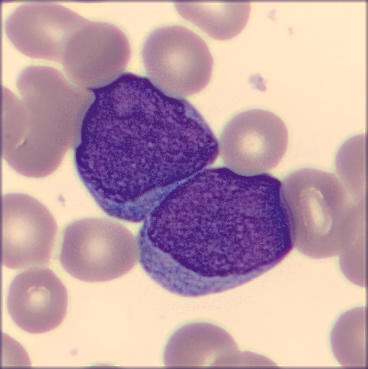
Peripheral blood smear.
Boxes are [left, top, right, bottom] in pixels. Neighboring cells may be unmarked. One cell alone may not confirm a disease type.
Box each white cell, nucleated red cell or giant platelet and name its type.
Myeloblast: [70, 71, 218, 222]
Myeloblast: [134, 163, 296, 296]